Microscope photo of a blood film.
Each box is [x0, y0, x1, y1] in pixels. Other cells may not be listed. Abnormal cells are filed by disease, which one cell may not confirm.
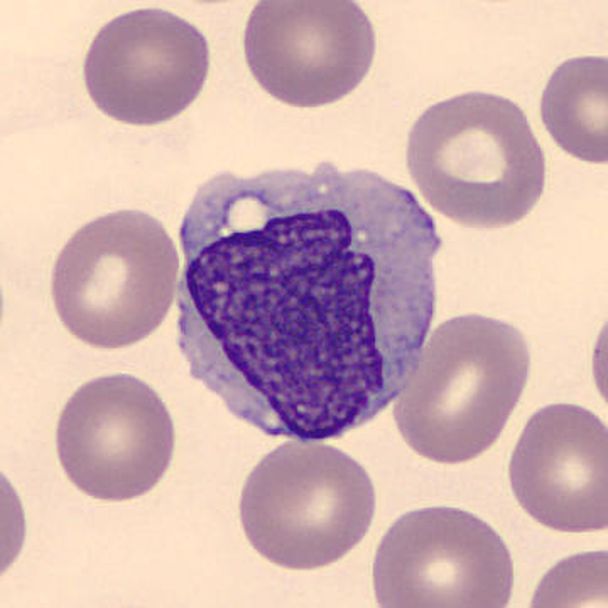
[175, 165, 441, 442]: hyperbasophilic/activated lymphocyte